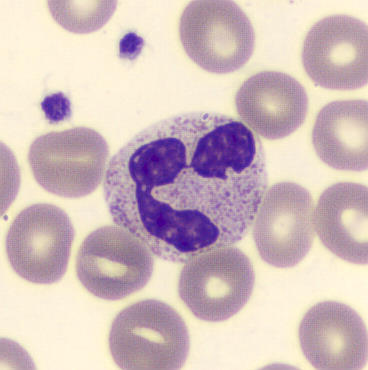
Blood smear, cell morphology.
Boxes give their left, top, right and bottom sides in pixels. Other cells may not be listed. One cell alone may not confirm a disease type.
Neutrophil: left=102, top=108, right=270, bottom=266